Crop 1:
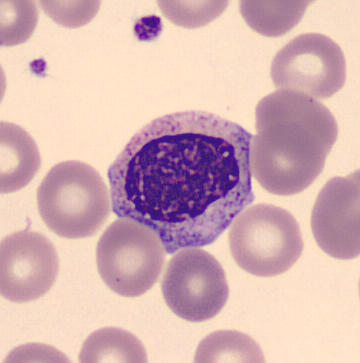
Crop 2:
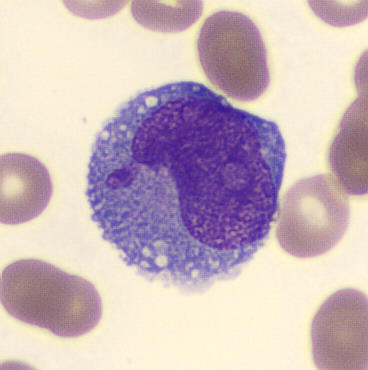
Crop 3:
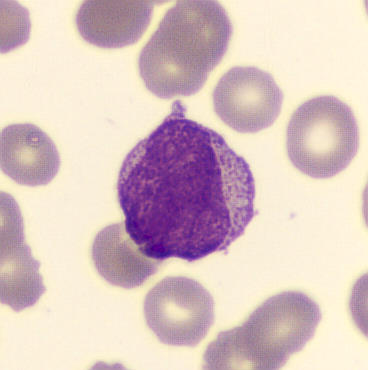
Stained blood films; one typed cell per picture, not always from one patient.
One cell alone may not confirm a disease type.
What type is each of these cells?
Crop 1: myelocyte
Crop 2: monoblast
Crop 3: acute promyelocytic leukemia (AML-M3) cell